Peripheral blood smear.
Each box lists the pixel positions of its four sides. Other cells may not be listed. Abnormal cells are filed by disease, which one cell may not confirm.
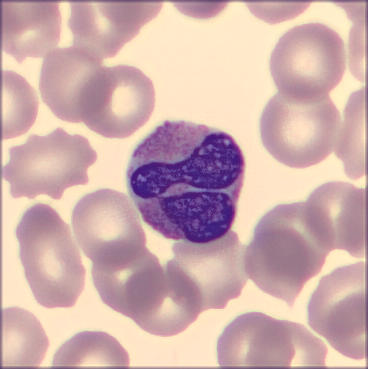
Eosinophil: left=126, top=117, right=246, bottom=243